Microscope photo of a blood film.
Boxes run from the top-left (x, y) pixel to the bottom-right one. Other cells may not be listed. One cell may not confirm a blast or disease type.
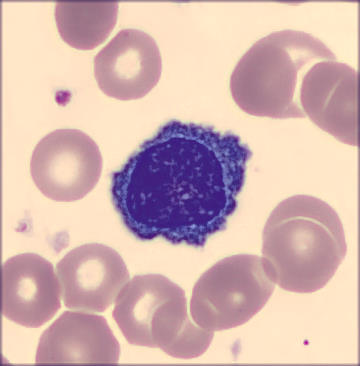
Hyperbasophilic/activated lymphocyte: (109, 116) to (250, 249)